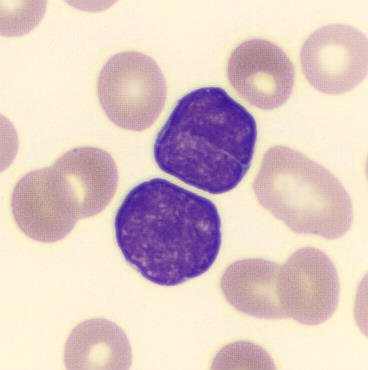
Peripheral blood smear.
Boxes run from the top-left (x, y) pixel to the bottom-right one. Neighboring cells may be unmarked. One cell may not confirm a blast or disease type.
Mantle cell lymphoma cell: (113, 174) to (225, 287)
Mantle cell lymphoma cell: (153, 82) to (259, 195)